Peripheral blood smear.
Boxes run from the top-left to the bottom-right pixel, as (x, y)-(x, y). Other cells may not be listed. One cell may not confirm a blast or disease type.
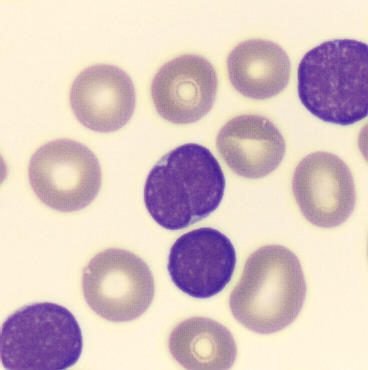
Follicular lymphoma cell: (6, 302)-(71, 367)
Follicular lymphoma cell: (139, 139)-(228, 230)
Follicular lymphoma cell: (165, 226)-(240, 298)
Follicular lymphoma cell: (287, 34)-(368, 133)
4 cells are marked: follicular lymphoma cell (4).